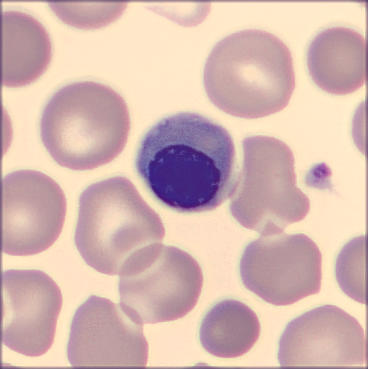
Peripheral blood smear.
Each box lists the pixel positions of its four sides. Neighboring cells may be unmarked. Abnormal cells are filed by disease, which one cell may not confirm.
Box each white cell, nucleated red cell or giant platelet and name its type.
Erythroblast: left=135, top=110, right=237, bottom=213